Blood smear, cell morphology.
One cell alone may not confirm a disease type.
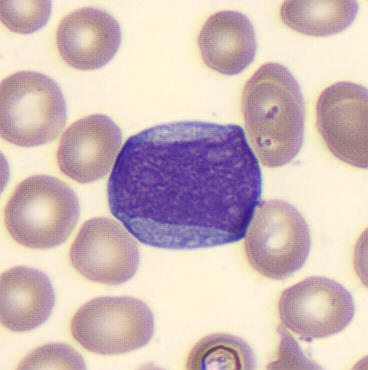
This is a myeloblast.